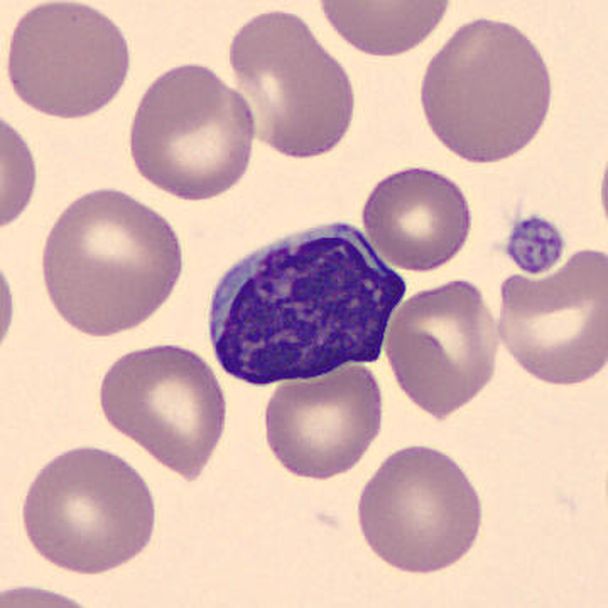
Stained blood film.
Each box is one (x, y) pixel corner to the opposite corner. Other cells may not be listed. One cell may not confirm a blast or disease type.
(207, 221) to (405, 387): chronic lymphocytic leukemia cell